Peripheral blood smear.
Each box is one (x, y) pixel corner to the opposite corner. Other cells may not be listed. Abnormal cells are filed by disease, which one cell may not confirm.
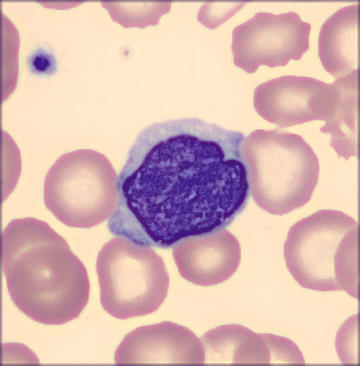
(111, 114) to (252, 249): follicular lymphoma cell